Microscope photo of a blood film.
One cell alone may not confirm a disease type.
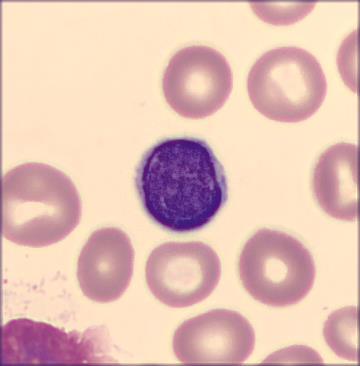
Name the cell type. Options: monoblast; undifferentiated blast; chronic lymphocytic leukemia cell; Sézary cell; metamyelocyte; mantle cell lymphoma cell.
This is a chronic lymphocytic leukemia cell.